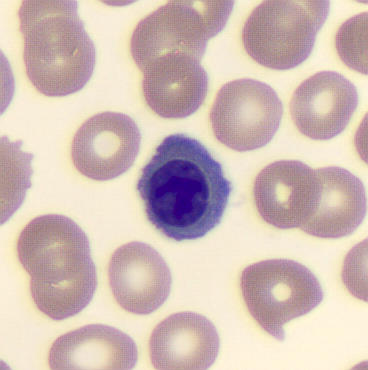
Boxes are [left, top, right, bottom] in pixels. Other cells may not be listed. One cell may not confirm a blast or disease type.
Blood smear, cell morphology.
Erythroblast: [135, 129, 235, 243]